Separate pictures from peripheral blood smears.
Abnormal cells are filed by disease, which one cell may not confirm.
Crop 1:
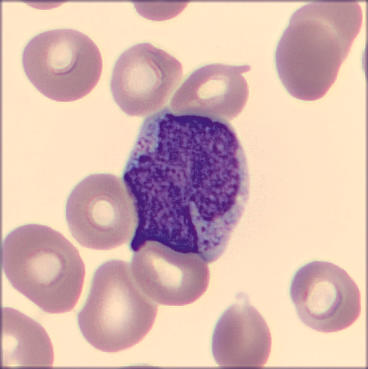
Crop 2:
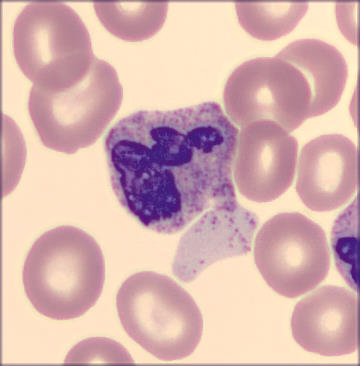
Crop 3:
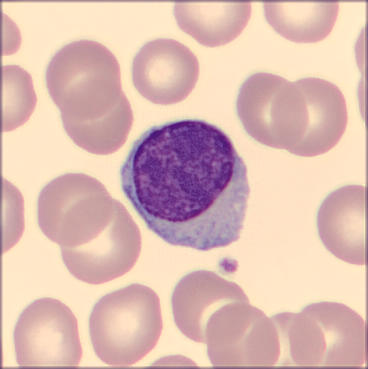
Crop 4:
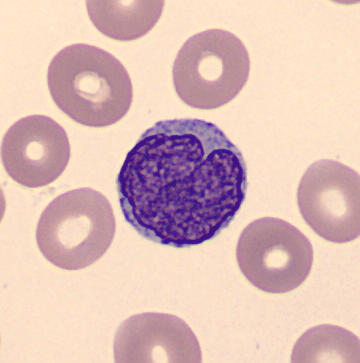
Crop 1: myeloblast
Crop 2: neutrophil
Crop 3: lymphocyte
Crop 4: monoblast